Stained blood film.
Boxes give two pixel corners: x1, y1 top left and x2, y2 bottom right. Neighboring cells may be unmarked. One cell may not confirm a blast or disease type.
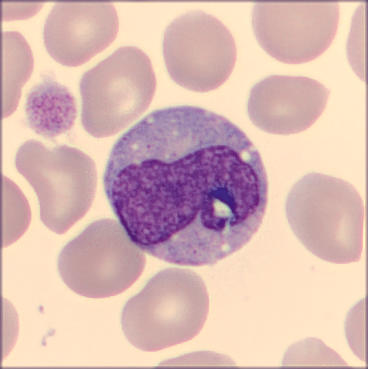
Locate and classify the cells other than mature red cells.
Monocyte: x1=101 y1=105 x2=270 y2=268